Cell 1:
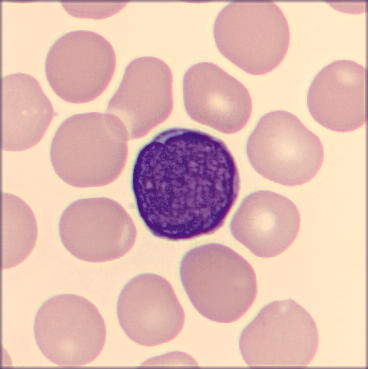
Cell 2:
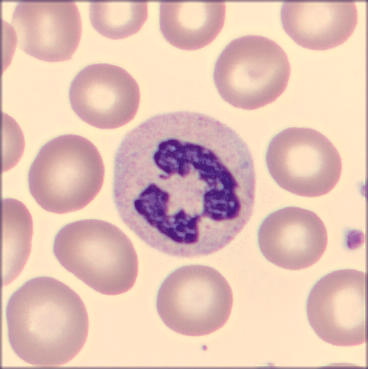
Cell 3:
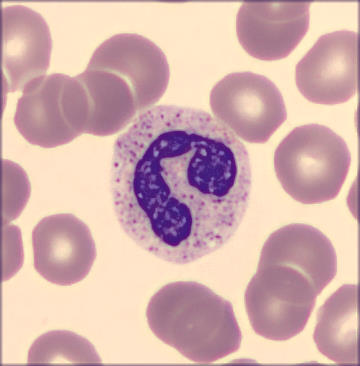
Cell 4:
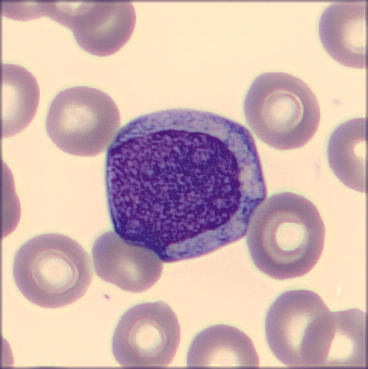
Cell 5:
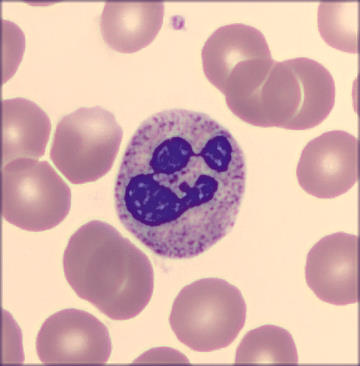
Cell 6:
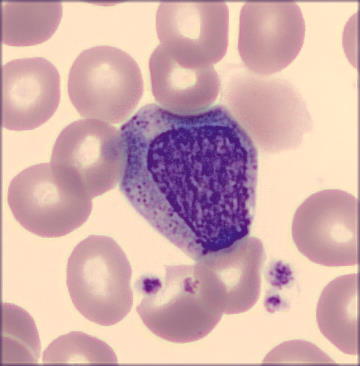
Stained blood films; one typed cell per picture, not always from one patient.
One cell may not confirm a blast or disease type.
Cell 1: Sézary cell
Cell 2: neutrophil
Cell 3: neutrophil
Cell 4: myeloblast
Cell 5: neutrophil
Cell 6: myelocyte